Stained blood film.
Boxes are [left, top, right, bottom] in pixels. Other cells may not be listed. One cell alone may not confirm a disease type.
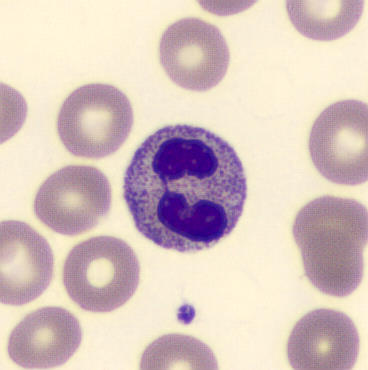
Neutrophil: [122, 120, 251, 256]